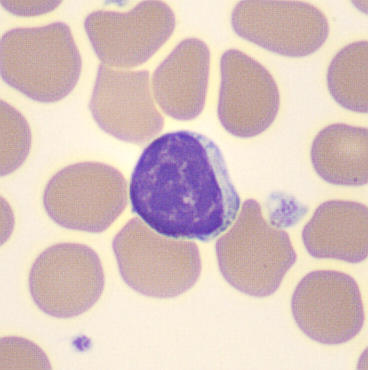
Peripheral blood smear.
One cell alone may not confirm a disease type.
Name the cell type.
The cell is a chronic lymphocytic leukemia cell.